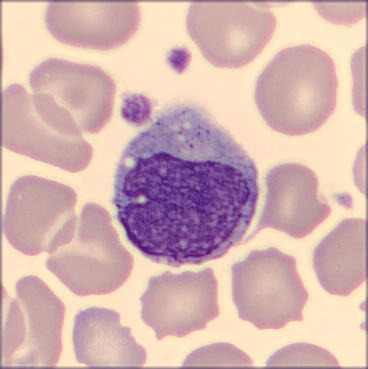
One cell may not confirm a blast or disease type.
Blood smear, cell morphology.
Cell type: monocyte.